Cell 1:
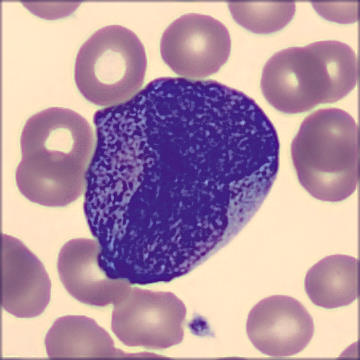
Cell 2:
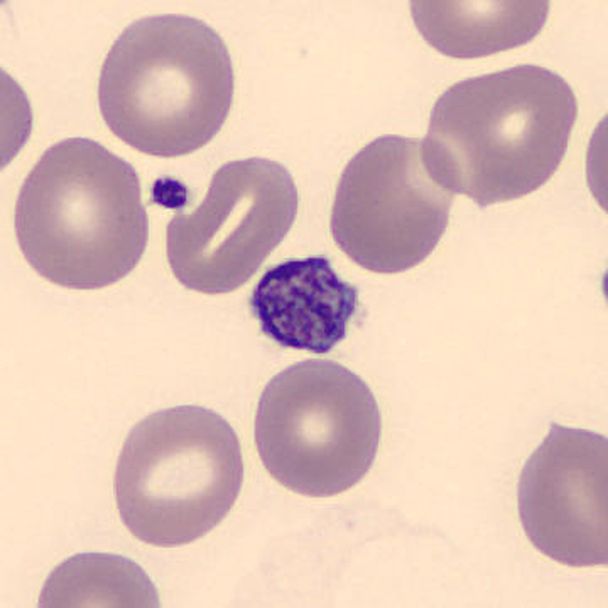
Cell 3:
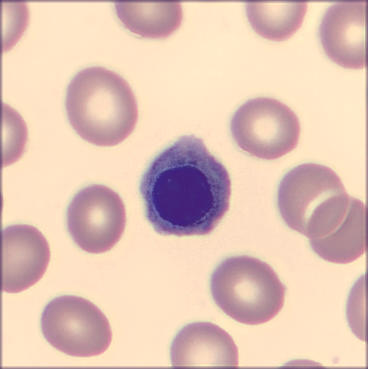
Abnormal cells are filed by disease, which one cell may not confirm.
Stained blood films; one typed cell per picture, not always from one patient.
Cell 1: acute promyelocytic leukemia (AML-M3) cell
Cell 2: giant platelet
Cell 3: erythroblast